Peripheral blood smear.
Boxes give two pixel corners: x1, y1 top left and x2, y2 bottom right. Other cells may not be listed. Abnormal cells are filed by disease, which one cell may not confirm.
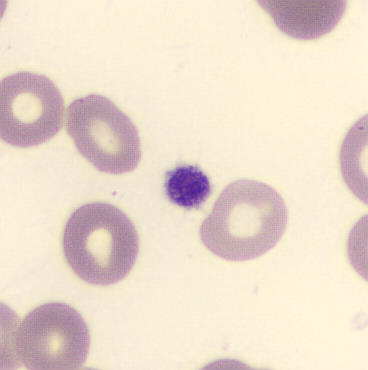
Giant platelet: x1=154 y1=149 x2=215 y2=216